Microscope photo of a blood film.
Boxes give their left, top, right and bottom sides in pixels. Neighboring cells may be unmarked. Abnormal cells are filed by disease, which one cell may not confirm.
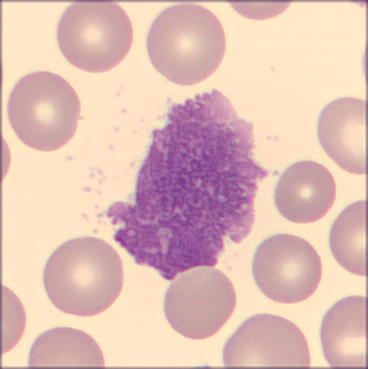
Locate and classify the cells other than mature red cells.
Lysed cell: left=111, top=91, right=262, bottom=282